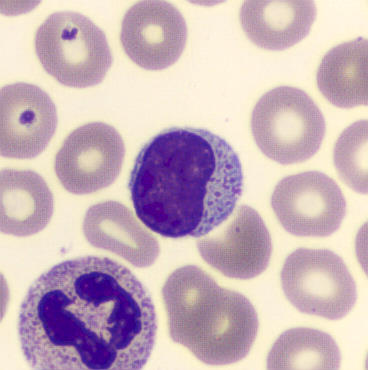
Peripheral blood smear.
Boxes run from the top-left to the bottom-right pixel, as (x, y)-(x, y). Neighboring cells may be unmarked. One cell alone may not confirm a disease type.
Large granular lymphocyte: (128, 122)-(243, 240)